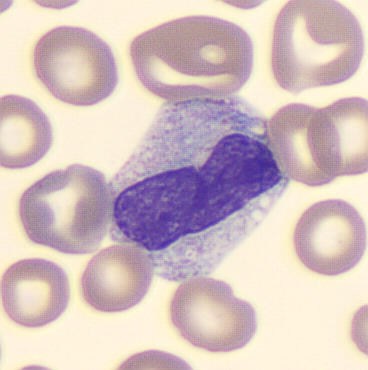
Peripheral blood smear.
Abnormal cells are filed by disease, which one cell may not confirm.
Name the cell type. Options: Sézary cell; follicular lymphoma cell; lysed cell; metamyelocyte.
This is a metamyelocyte.